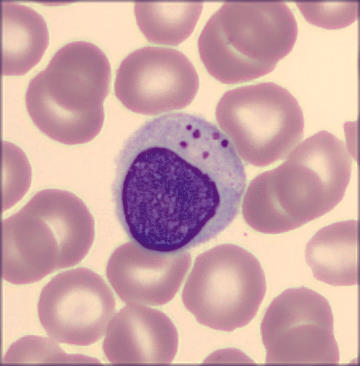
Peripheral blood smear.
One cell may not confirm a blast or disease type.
Cell type: large granular lymphocyte.